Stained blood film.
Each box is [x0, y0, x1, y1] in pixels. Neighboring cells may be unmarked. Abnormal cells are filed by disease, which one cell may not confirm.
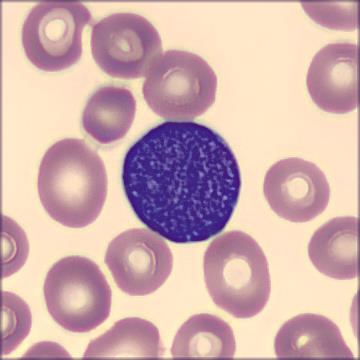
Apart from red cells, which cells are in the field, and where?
Undifferentiated blast: [120, 118, 244, 245]